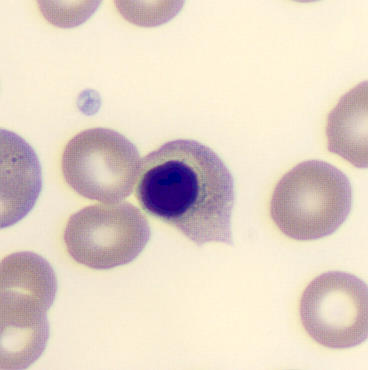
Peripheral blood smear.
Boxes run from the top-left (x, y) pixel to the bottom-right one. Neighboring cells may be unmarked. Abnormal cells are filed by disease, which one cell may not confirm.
Erythroblast: (139, 135) to (237, 246)